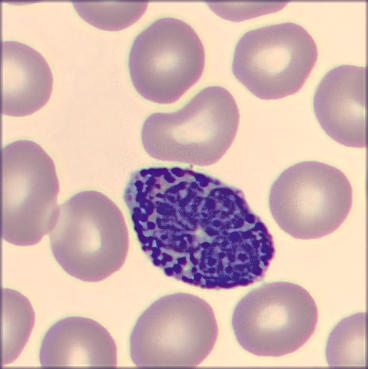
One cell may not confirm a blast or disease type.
Stained blood film.
The cell is a basophil.